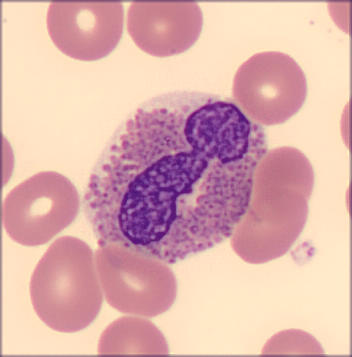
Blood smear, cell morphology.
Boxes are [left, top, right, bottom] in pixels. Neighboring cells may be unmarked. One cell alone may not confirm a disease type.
Eosinophil: [85, 86, 265, 267]